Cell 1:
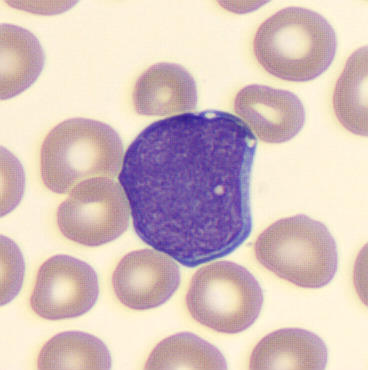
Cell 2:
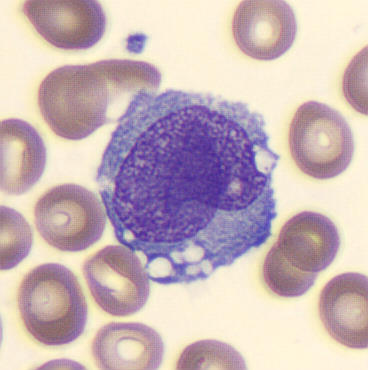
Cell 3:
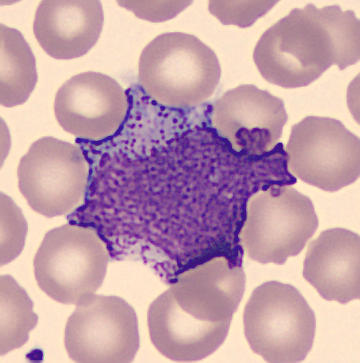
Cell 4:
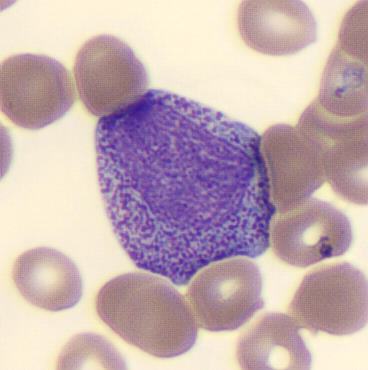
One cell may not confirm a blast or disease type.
Separate pictures from peripheral blood smears.
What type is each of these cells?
Cell 1: mantle cell lymphoma cell
Cell 2: monoblast
Cell 3: promyelocyte
Cell 4: promyelocyte